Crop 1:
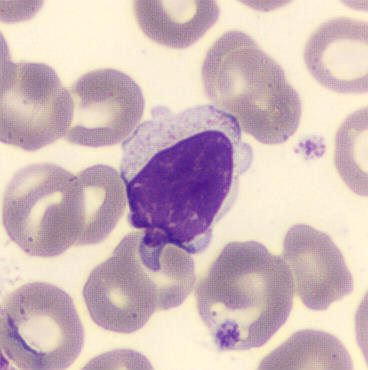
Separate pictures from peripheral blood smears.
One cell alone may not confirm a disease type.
Large granular lymphocyte.
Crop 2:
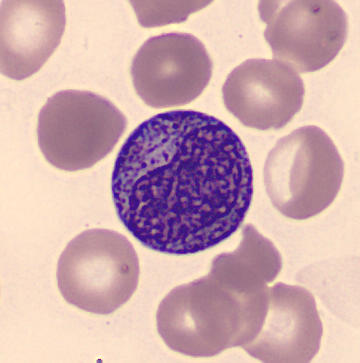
Promyelocyte.